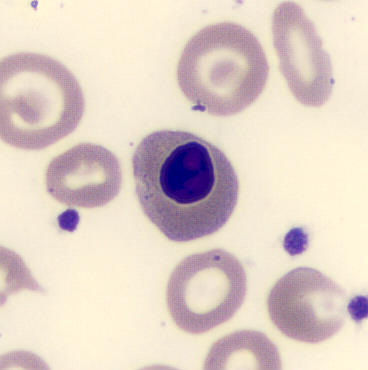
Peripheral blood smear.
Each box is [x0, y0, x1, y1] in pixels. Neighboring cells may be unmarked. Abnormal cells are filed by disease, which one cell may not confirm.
Erythroblast: [133, 125, 240, 241]